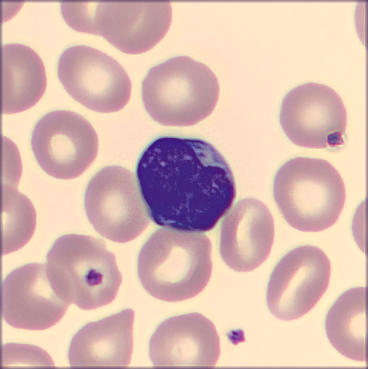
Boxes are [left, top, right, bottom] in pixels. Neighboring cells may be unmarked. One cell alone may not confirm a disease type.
Blood smear, cell morphology.
Chronic lymphocytic leukemia cell: [133, 132, 236, 232]